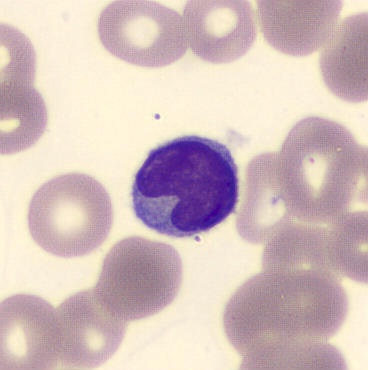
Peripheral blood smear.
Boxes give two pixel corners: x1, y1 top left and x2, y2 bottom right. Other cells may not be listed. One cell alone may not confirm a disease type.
x1=128 y1=133 x2=240 y2=240: lymphocyte